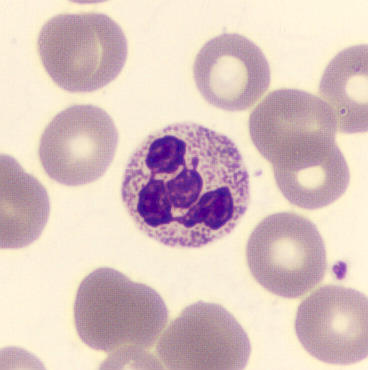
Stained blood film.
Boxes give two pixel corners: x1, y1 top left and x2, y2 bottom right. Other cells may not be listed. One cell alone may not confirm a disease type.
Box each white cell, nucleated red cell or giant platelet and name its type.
Neutrophil: x1=120 y1=118 x2=252 y2=251